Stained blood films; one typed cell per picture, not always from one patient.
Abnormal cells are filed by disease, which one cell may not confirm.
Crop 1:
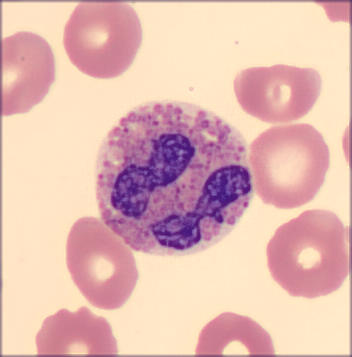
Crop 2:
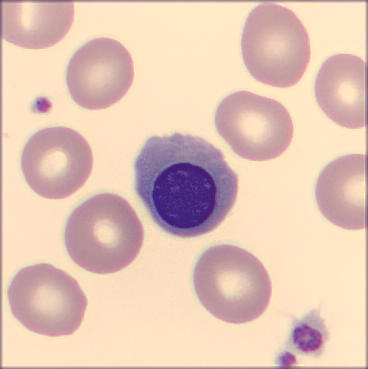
Crop 1: eosinophil
Crop 2: erythroblast